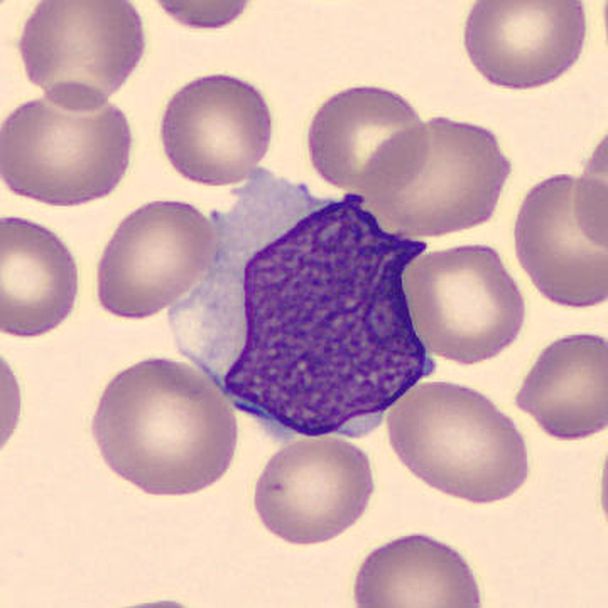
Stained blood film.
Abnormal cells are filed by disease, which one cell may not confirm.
Myeloblast.